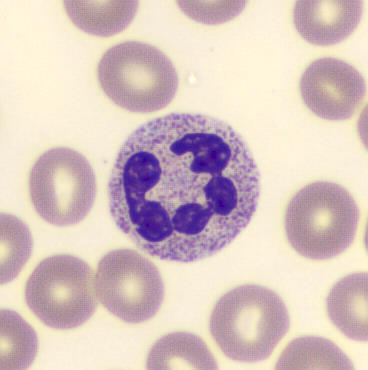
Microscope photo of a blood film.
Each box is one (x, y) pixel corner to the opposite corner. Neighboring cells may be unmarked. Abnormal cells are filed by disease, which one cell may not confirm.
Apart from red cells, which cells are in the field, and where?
Neutrophil: (105, 109) to (263, 265)